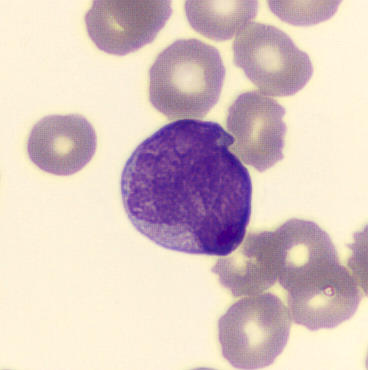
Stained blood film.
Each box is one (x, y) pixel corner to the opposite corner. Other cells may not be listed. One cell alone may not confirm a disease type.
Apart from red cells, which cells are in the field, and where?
Acute promyelocytic leukemia (AML-M3) cell: (116, 116) to (256, 259)